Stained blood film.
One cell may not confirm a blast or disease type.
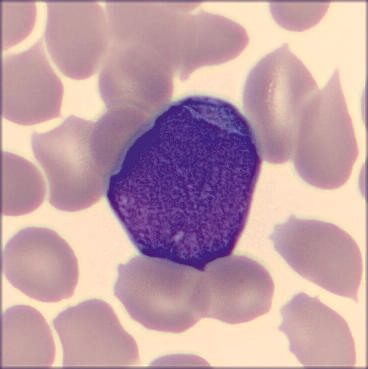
The cell is a myeloblast.